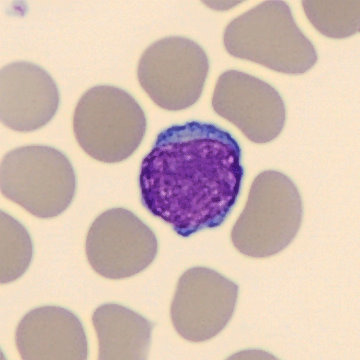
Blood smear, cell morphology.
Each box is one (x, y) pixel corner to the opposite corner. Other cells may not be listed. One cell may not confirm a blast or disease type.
Lymphocyte: (136, 116) to (247, 238)